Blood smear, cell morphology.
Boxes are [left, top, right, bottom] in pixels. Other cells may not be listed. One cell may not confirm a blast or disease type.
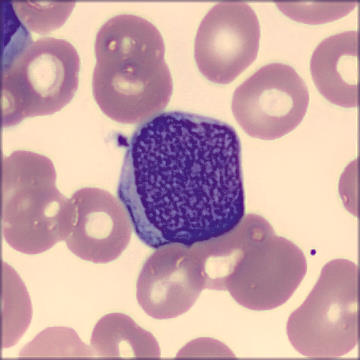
[117, 107, 247, 256]: undifferentiated blast